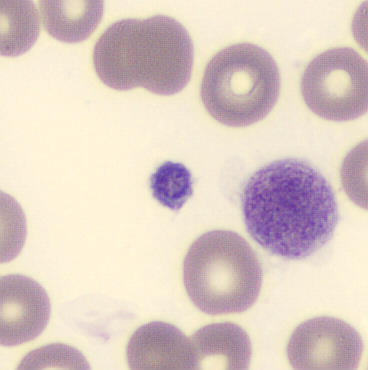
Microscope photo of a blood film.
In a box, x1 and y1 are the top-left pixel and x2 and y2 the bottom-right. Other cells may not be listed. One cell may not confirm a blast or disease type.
Giant platelet: x1=123 y1=127 x2=224 y2=234